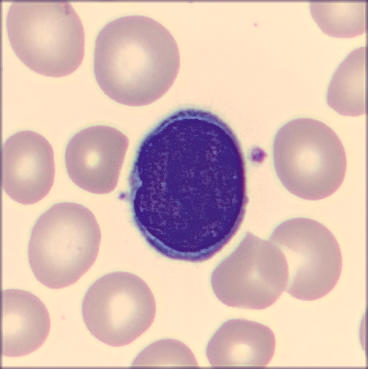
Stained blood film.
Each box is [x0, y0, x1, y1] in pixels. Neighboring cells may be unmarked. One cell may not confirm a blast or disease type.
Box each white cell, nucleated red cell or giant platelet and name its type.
Sézary cell: [127, 106, 248, 262]